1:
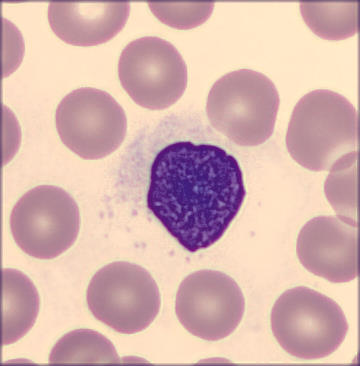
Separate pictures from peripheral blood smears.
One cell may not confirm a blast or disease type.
Lysed cell.
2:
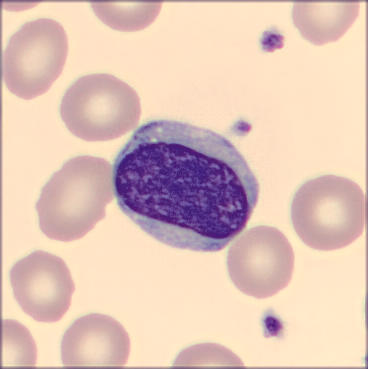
Chronic lymphocytic leukemia cell.
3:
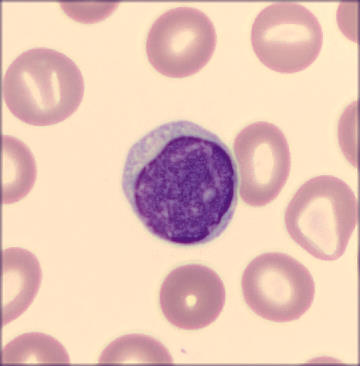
Chronic lymphocytic leukemia cell.
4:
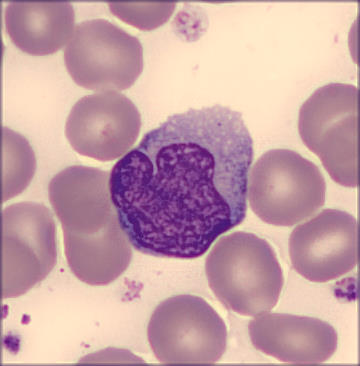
Hyperbasophilic/activated lymphocyte.
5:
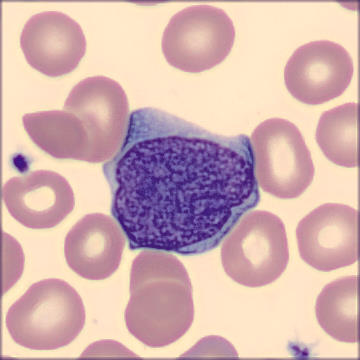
Sézary cell.
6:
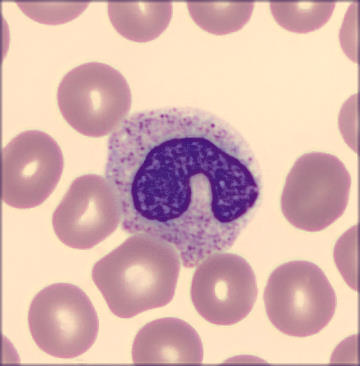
Metamyelocyte.
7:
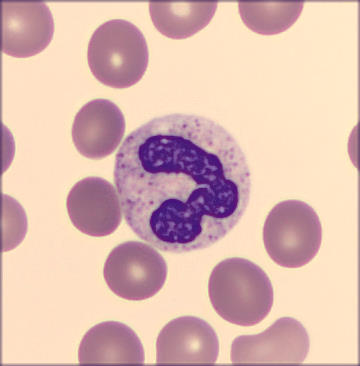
Neutrophil.
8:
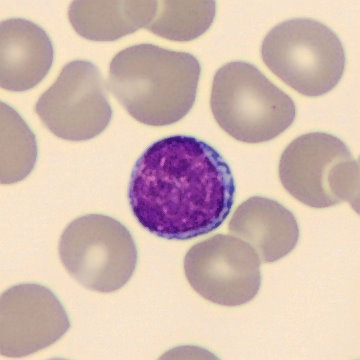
Chronic lymphocytic leukemia cell.